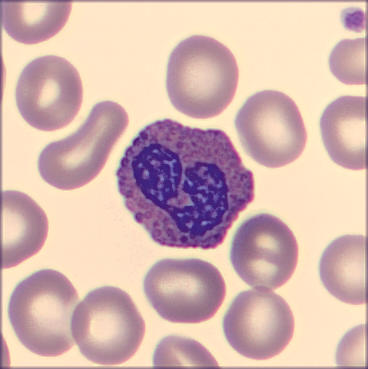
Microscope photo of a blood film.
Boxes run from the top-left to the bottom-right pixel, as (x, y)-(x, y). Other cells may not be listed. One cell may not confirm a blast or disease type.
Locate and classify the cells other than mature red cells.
Eosinophil: (115, 114)-(252, 253)